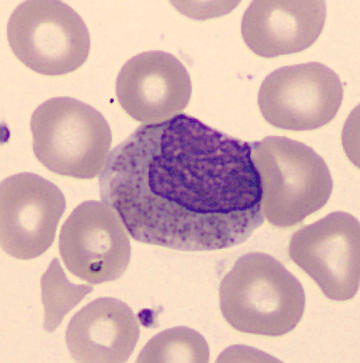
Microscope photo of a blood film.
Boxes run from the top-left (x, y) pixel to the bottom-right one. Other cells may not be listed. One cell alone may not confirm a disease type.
Myelocyte: (98, 111) to (266, 254)